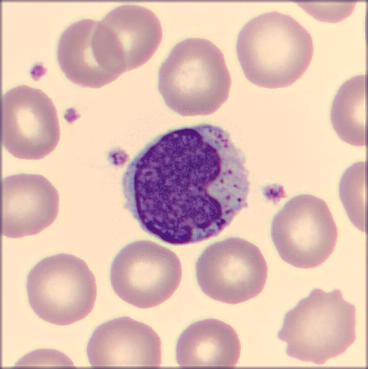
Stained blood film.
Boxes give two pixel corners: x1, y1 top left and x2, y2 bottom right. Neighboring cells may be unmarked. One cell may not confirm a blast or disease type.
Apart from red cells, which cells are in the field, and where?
Large granular lymphocyte: x1=122 y1=122 x2=250 y2=246